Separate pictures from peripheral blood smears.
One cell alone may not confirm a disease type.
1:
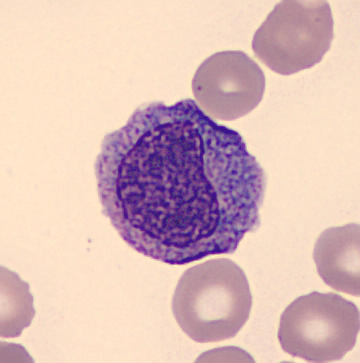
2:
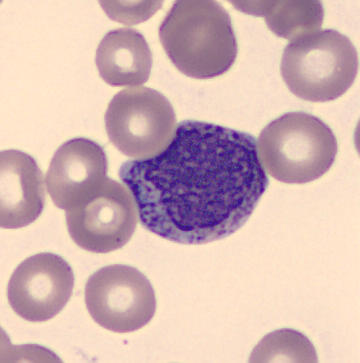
1: promyelocyte
2: myelocyte